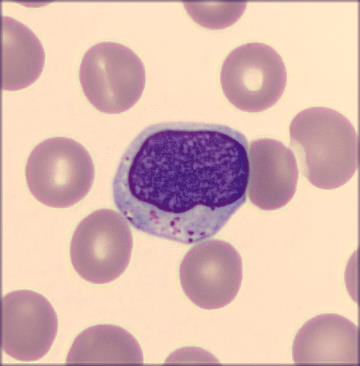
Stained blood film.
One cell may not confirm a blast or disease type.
Cell type: large granular lymphocyte.